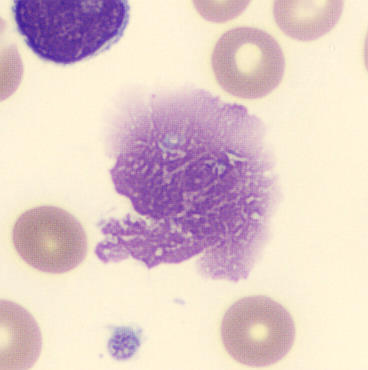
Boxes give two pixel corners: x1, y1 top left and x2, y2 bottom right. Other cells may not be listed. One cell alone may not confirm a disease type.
Microscope photo of a blood film.
Lysed cell: x1=104 y1=84 x2=279 y2=284